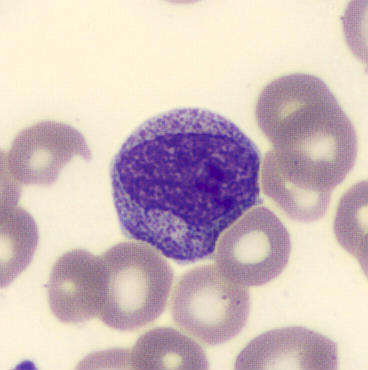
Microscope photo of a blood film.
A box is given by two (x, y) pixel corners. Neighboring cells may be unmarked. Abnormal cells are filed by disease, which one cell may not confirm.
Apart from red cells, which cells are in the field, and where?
Myelocyte: (108, 103)-(264, 264)